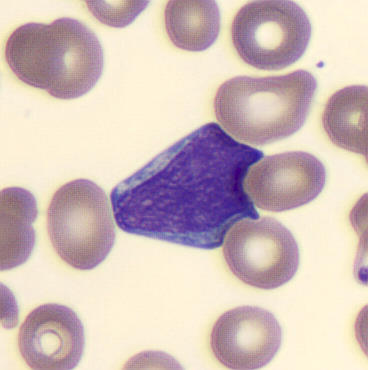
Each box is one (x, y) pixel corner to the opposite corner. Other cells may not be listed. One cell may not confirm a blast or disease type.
Stained blood film.
Undifferentiated blast: (106, 120) to (266, 252)